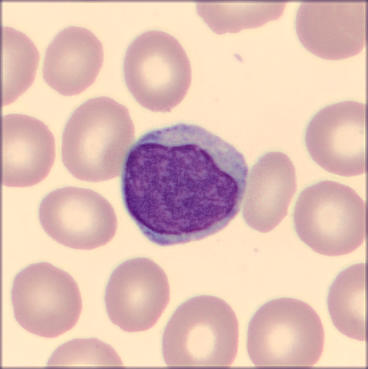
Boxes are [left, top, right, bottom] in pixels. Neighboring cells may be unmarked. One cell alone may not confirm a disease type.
Stained blood film.
[119, 123, 248, 247]: lymphocyte